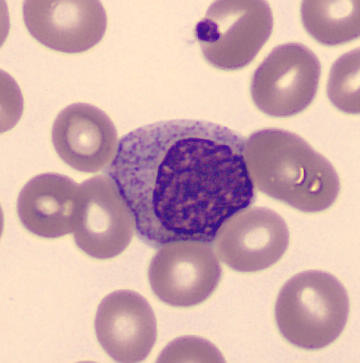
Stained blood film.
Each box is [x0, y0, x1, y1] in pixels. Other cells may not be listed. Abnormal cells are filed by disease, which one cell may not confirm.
Myelocyte: [106, 116, 256, 251]